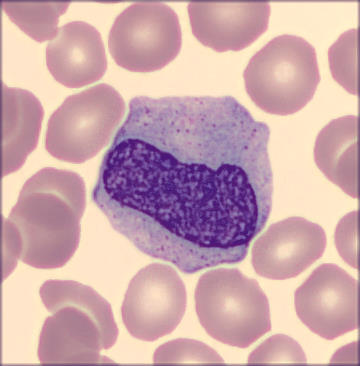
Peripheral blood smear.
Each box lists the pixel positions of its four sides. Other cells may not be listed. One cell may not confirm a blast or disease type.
left=90, top=94, right=275, bottom=275: monocyte